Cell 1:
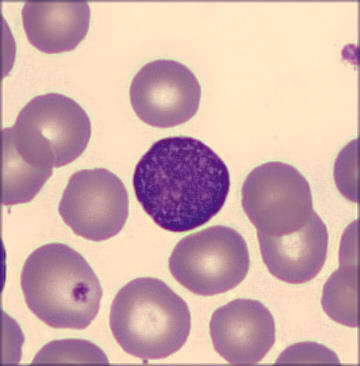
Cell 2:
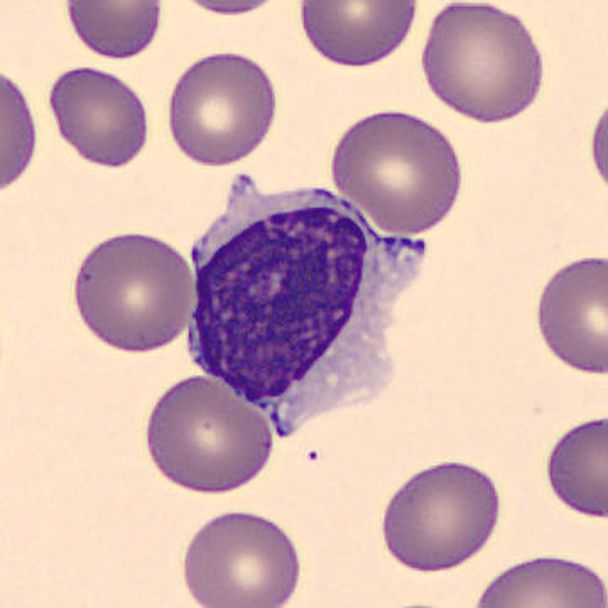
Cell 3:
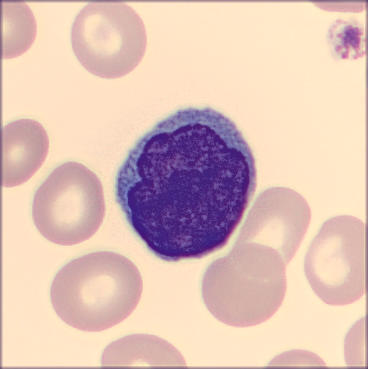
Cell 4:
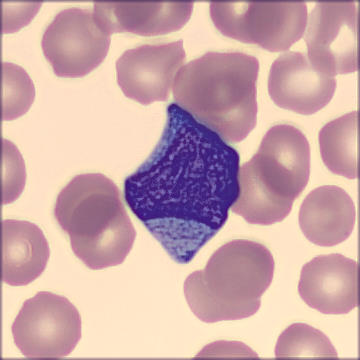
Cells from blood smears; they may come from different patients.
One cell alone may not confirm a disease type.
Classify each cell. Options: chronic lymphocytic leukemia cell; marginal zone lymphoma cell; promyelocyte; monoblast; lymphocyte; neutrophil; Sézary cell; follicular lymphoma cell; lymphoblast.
Cell 1: follicular lymphoma cell
Cell 2: marginal zone lymphoma cell
Cell 3: Sézary cell
Cell 4: lymphoblast